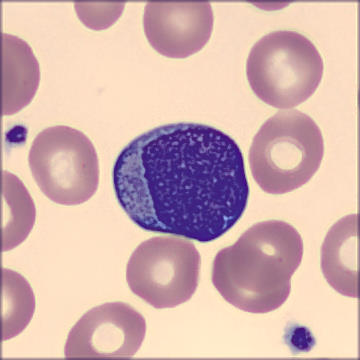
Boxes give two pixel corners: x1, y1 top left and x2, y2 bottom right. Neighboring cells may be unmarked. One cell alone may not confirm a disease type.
Microscope photo of a blood film.
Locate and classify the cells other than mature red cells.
Myeloblast: x1=112 y1=119 x2=250 y2=243